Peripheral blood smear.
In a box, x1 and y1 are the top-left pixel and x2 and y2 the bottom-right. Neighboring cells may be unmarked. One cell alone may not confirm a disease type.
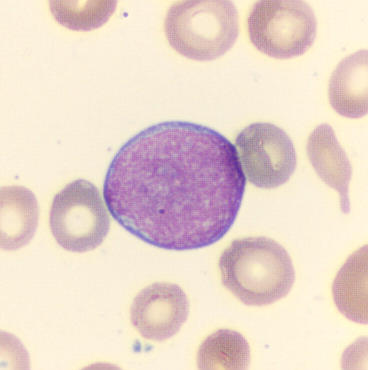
x1=100 y1=117 x2=248 y2=254: lymphoblast